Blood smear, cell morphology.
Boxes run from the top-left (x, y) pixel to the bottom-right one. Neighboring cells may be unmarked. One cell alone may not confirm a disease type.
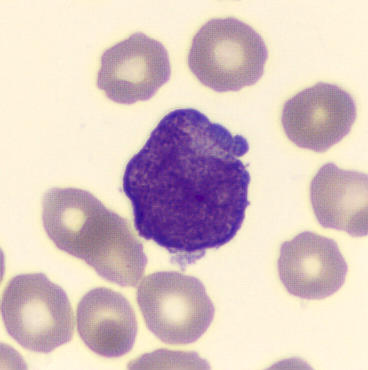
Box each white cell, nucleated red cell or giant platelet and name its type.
Acute promyelocytic leukemia (AML-M3) cell: (121, 106) to (254, 264)